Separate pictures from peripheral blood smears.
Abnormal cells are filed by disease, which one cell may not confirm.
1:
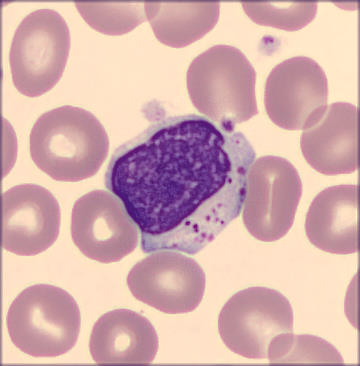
Large granular lymphocyte.
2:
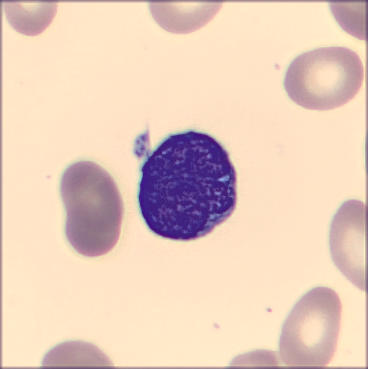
Acute promyelocytic leukemia (AML-M3) cell.
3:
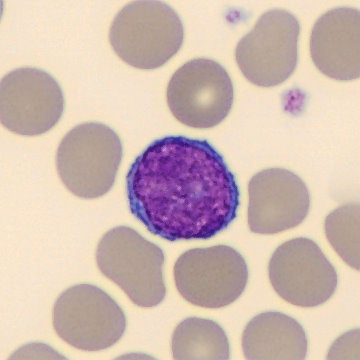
Lymphocyte.
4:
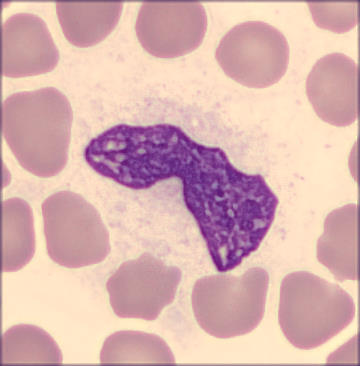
Lysed cell.
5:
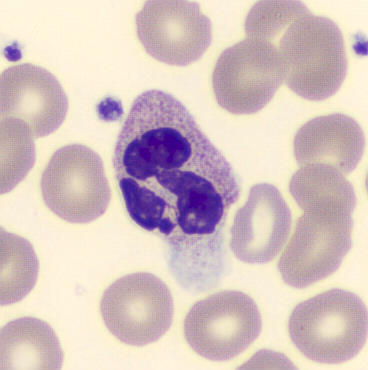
Neutrophil.
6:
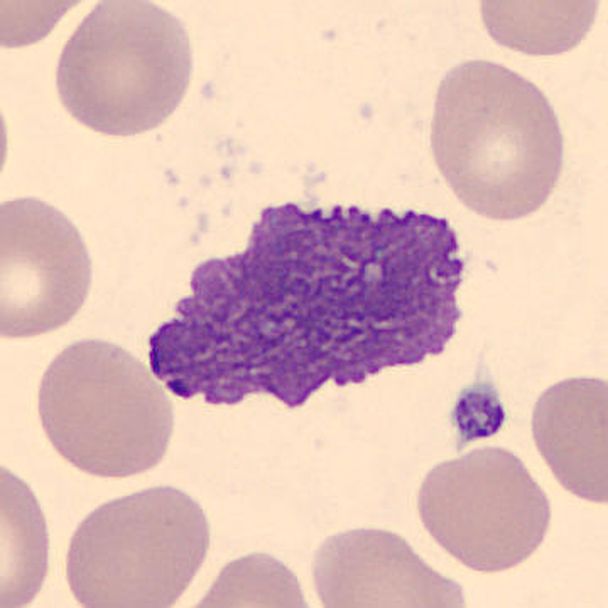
Lysed cell.